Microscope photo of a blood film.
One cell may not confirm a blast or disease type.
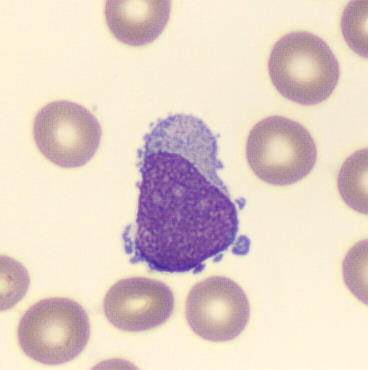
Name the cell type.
The cell is an undifferentiated blast.